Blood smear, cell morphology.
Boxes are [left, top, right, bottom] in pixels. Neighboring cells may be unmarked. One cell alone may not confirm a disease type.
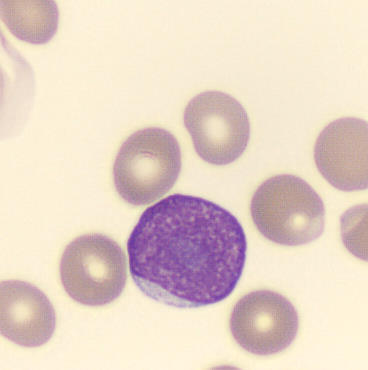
Undifferentiated blast: [126, 190, 248, 311]